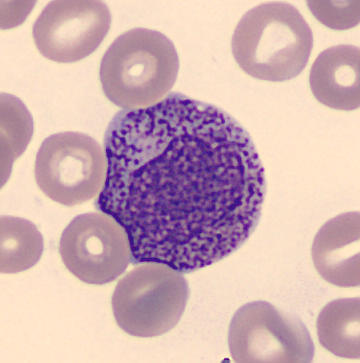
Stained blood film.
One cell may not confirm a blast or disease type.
The cell is a promyelocyte.